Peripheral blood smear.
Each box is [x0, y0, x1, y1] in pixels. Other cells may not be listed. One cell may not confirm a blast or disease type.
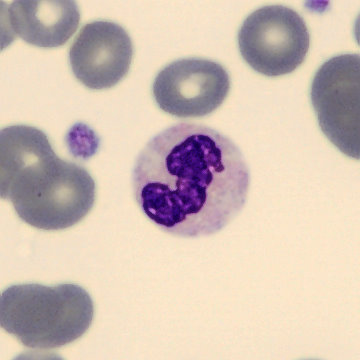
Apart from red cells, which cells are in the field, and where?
Neutrophil: [131, 119, 252, 240]